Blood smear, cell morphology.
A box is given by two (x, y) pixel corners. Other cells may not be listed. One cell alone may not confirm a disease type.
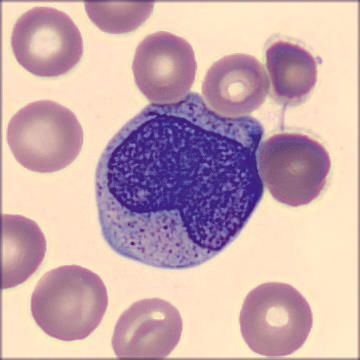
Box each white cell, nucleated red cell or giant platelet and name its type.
Acute promyelocytic leukemia (AML-M3) cell: (91, 90)-(269, 272)